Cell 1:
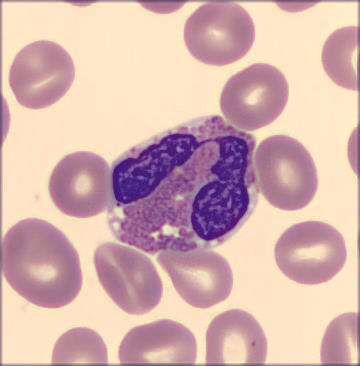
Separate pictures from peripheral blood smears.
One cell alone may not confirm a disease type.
Eosinophil.
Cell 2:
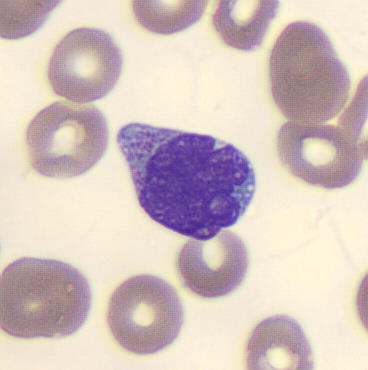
Myeloblast.
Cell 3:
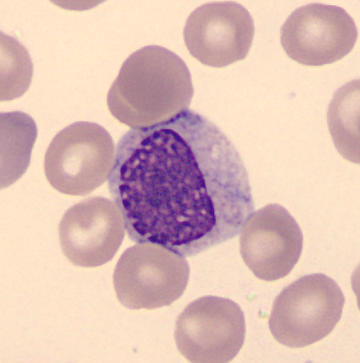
Myelocyte.